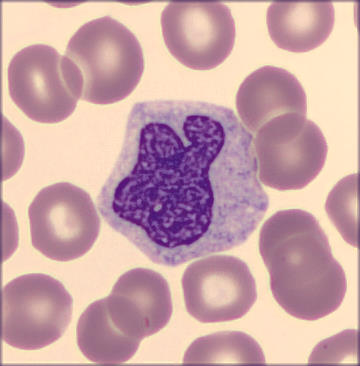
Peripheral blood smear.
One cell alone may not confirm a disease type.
Monocyte.